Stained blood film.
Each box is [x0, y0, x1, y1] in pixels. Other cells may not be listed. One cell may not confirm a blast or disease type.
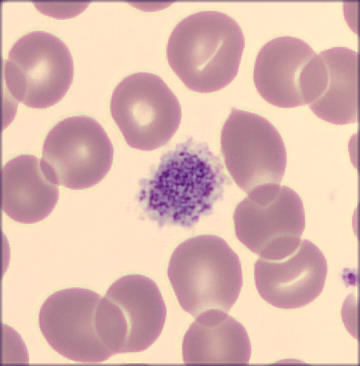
[136, 139, 224, 230]: giant platelet